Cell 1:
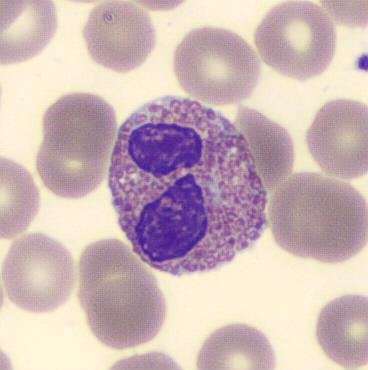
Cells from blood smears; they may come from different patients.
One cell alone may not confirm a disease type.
Eosinophil.
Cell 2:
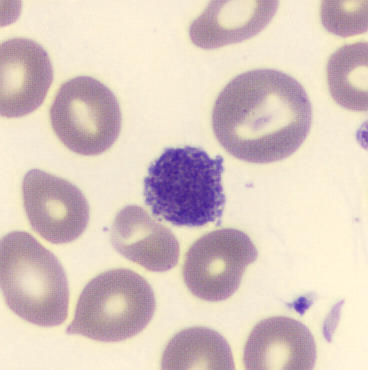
Giant platelet.
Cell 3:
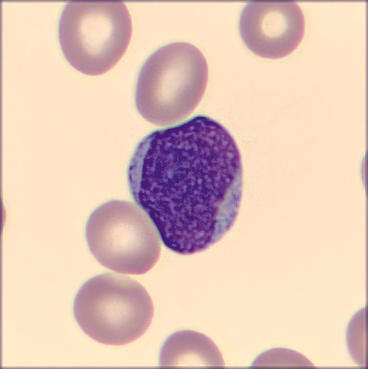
Lymphoblast.
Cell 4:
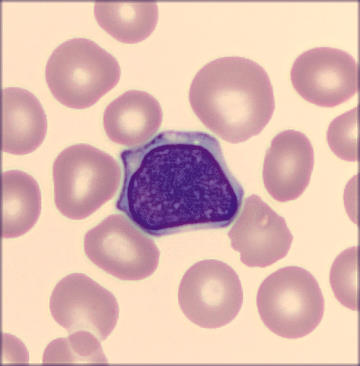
Lymphocyte.